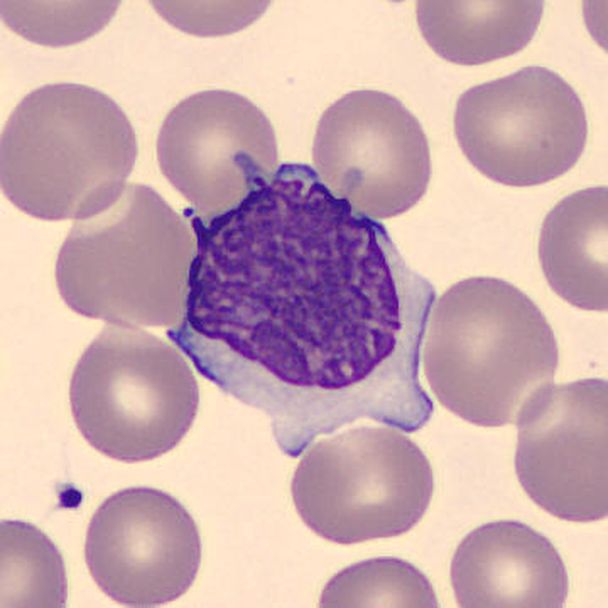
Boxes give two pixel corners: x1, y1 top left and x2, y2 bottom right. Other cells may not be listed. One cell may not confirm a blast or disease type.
Microscope photo of a blood film.
Marginal zone lymphoma cell: x1=166 y1=162 x2=435 y2=457